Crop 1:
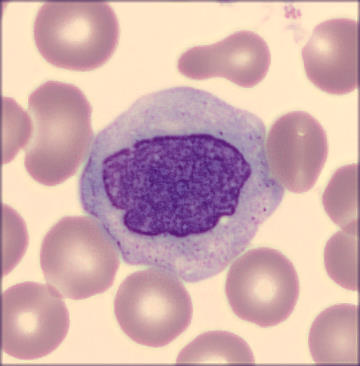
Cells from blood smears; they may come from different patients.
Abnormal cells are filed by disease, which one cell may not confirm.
Monocyte.
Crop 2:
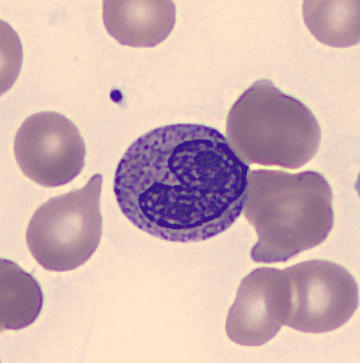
Metamyelocyte.
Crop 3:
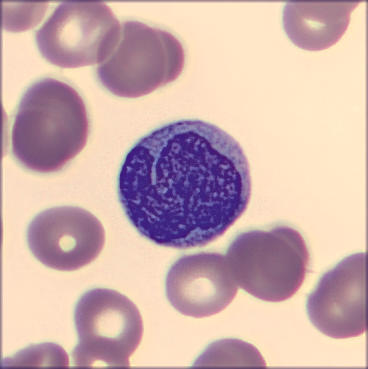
Monocyte.
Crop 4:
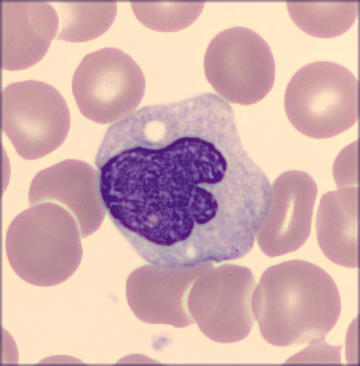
Monocyte.